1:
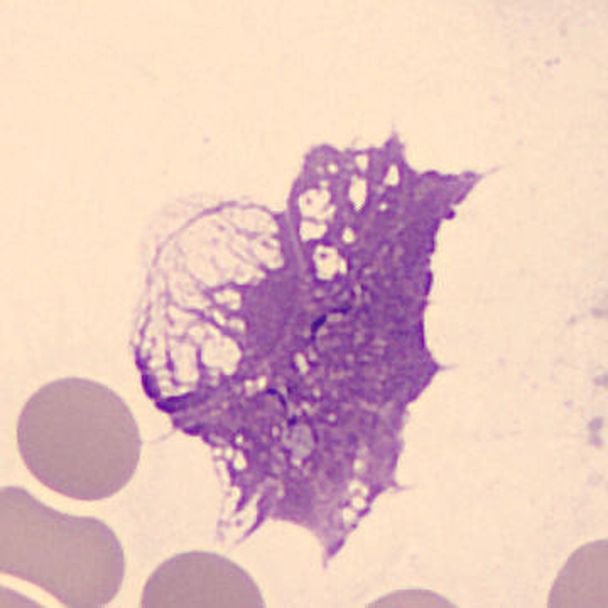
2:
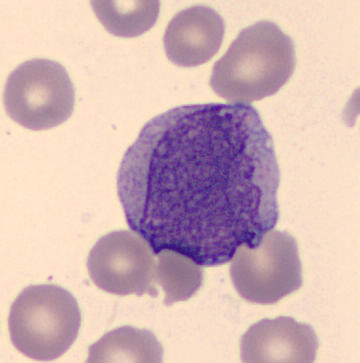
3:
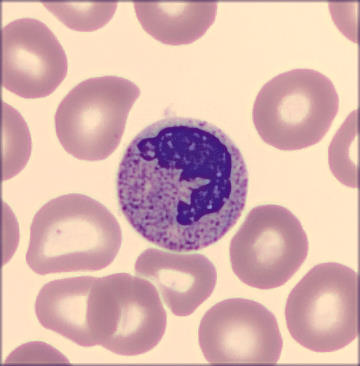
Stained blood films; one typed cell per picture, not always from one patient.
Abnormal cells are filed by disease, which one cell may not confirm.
1: lysed cell
2: acute promyelocytic leukemia (AML-M3) cell
3: neutrophil